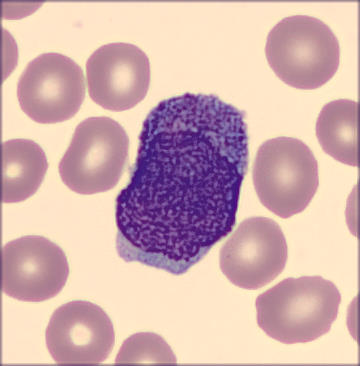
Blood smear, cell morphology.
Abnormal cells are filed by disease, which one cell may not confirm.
Classified as an acute promyelocytic leukemia (AML-M3) cell.